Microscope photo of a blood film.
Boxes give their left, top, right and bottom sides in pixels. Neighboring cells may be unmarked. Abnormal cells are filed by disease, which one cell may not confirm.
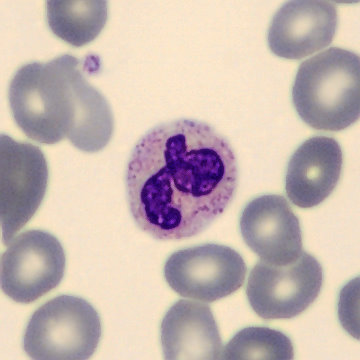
Neutrophil: left=123, top=115, right=240, bottom=242